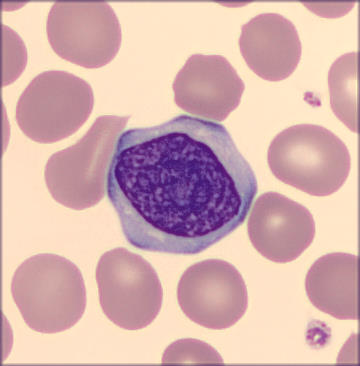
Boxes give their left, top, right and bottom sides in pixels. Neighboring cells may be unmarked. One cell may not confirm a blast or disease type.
Peripheral blood smear.
Hyperbasophilic/activated lymphocyte: left=104, top=114, right=256, bottom=257